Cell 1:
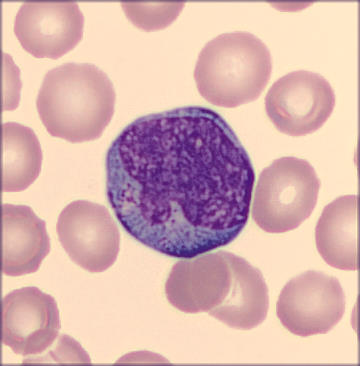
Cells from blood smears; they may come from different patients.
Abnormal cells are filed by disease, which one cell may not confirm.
Hyperbasophilic/activated lymphocyte.
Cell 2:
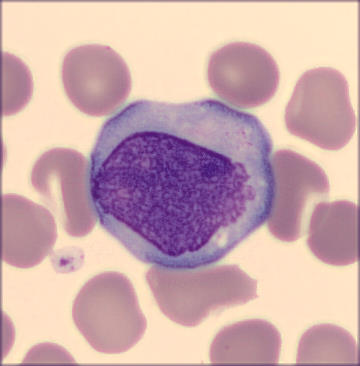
Hyperbasophilic/activated lymphocyte.